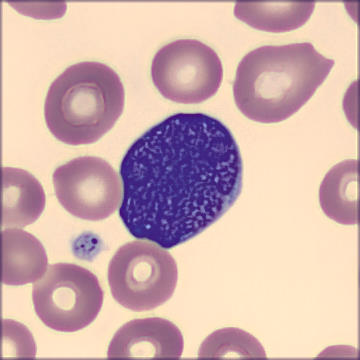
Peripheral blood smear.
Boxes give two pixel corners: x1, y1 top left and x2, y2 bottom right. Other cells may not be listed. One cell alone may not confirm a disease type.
x1=117 y1=111 x2=246 y2=250: undifferentiated blast